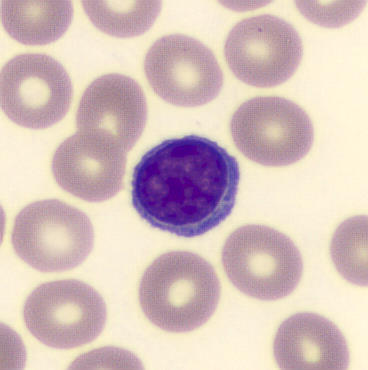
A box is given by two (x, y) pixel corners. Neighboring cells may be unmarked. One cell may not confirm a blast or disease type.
Blood smear, cell morphology.
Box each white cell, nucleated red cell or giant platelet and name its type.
Lymphocyte: (128, 132)-(242, 240)